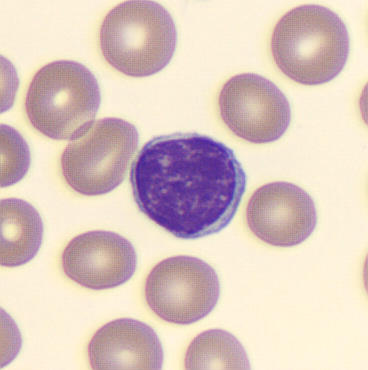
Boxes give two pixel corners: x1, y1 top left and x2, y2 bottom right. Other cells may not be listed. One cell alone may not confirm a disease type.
Peripheral blood smear.
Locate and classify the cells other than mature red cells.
Chronic lymphocytic leukemia cell: x1=128 y1=127 x2=249 y2=241